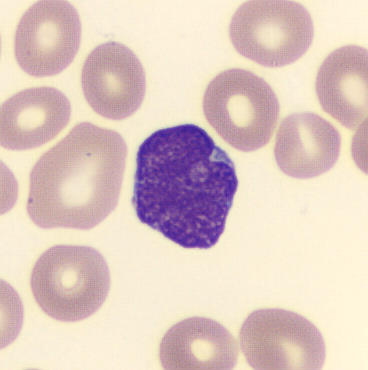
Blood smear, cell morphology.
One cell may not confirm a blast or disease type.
Mantle cell lymphoma cell.